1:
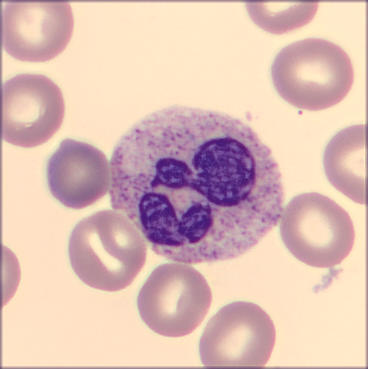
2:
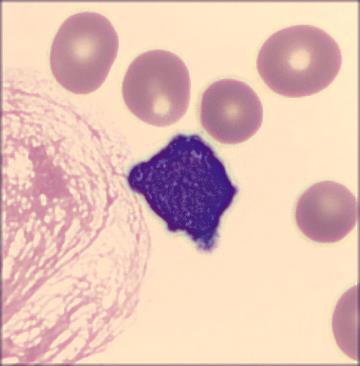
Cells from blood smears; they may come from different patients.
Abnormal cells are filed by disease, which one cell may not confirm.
1: neutrophil
2: lymphoblast